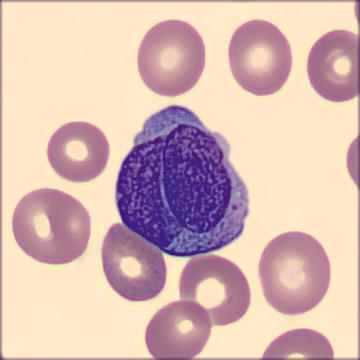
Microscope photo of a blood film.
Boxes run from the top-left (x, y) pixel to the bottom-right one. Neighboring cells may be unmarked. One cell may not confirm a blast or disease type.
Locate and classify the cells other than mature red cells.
Acute promyelocytic leukemia (AML-M3) cell: (112, 105) to (251, 258)